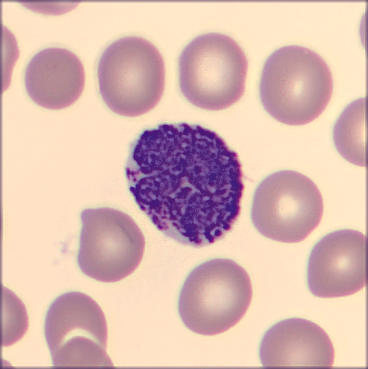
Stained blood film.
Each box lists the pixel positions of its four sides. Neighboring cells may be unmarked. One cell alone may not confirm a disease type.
Basophil: left=124, top=119, right=245, bottom=248